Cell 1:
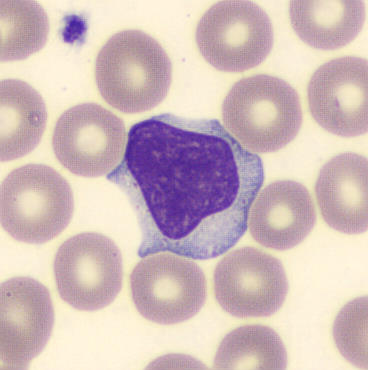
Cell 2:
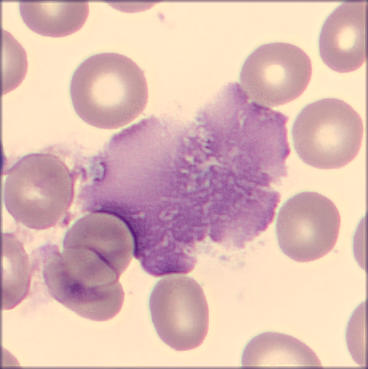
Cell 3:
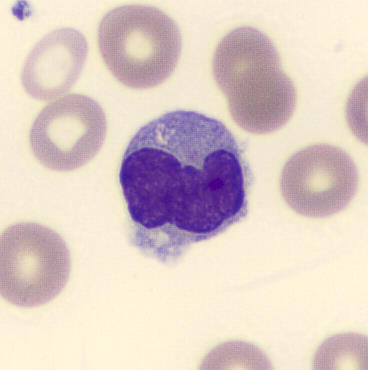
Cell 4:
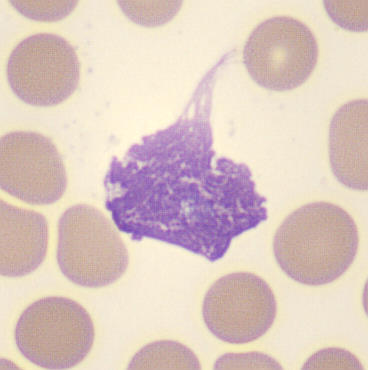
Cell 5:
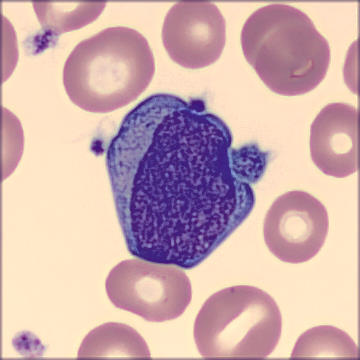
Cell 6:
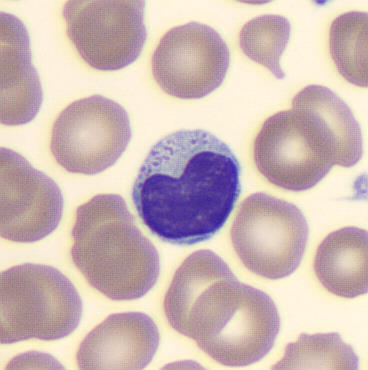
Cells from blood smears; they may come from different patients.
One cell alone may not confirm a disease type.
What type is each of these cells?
Cell 1: hyperbasophilic/activated lymphocyte
Cell 2: lysed cell
Cell 3: monocyte
Cell 4: lysed cell
Cell 5: myeloblast
Cell 6: large granular lymphocyte